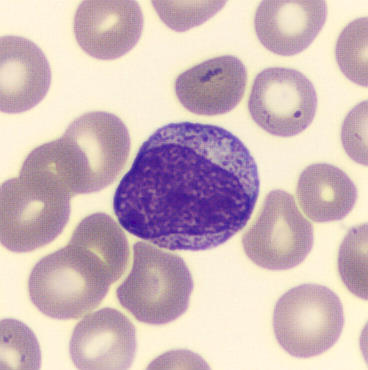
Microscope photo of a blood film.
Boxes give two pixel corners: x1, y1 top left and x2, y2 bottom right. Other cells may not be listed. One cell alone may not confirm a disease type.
x1=113 y1=119 x2=263 y2=254: myelocyte